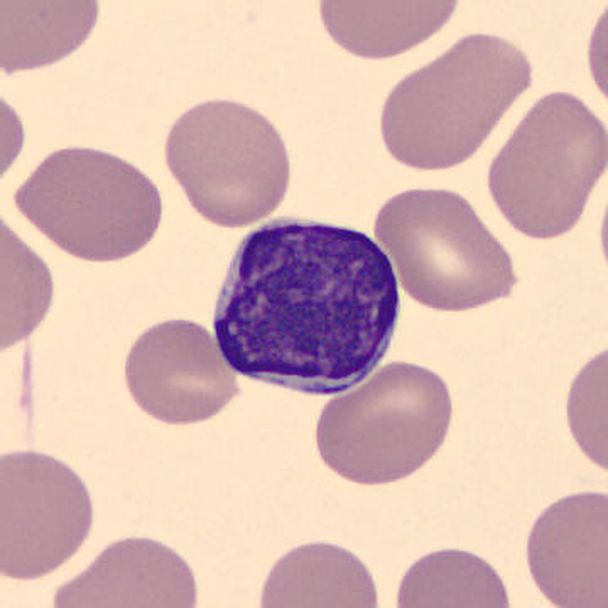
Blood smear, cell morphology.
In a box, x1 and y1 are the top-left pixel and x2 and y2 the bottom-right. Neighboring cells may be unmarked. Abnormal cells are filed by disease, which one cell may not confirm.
Chronic lymphocytic leukemia cell: x1=212 y1=217 x2=400 y2=397